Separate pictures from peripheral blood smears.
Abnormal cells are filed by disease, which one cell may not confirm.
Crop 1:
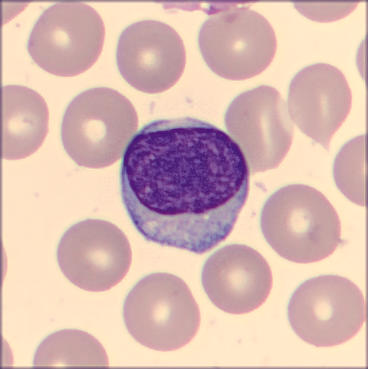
Chronic lymphocytic leukemia cell.
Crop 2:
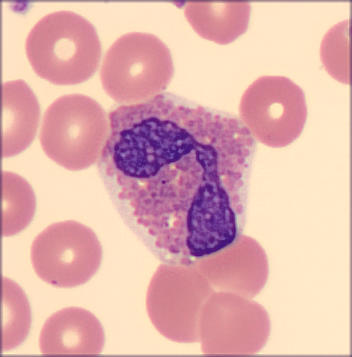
Eosinophil.
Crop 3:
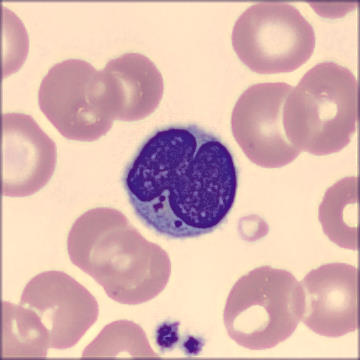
Large granular lymphocyte.
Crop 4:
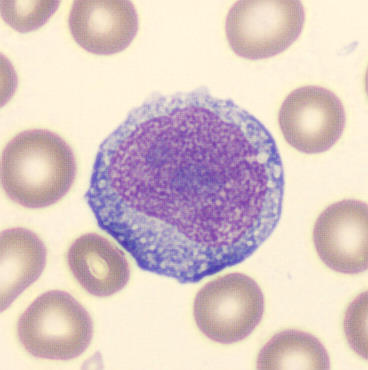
Monoblast.
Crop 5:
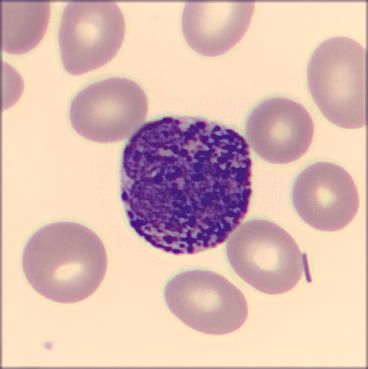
Basophil.
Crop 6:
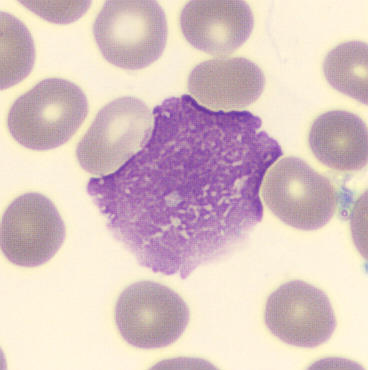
Lysed cell.